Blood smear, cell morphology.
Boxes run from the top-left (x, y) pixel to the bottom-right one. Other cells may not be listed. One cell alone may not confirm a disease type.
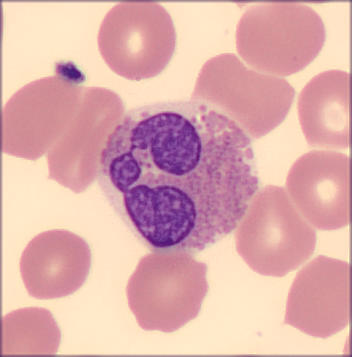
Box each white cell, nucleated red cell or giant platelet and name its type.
Eosinophil: (97, 98) to (259, 254)